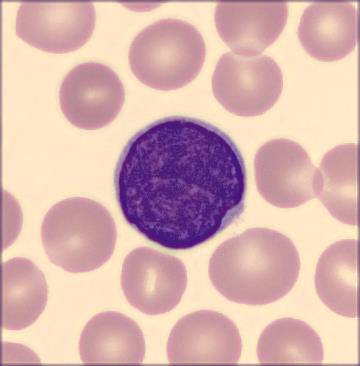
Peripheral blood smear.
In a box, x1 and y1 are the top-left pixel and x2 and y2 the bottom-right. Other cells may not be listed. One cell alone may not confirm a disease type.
Lymphocyte: x1=114 y1=115 x2=250 y2=251